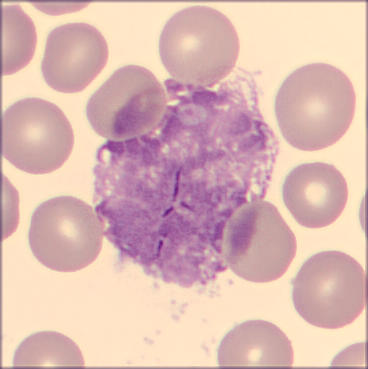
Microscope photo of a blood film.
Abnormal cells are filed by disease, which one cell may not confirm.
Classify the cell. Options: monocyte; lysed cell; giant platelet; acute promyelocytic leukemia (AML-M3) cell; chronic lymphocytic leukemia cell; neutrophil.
Lysed cell.